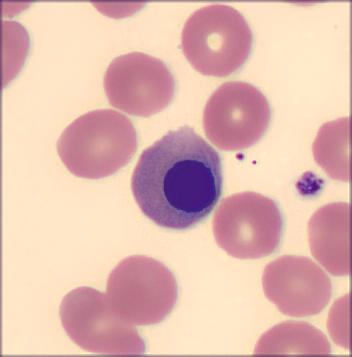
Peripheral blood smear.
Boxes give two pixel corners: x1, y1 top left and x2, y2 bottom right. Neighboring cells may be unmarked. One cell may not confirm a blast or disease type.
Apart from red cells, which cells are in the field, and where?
Erythroblast: x1=131 y1=128 x2=223 y2=231